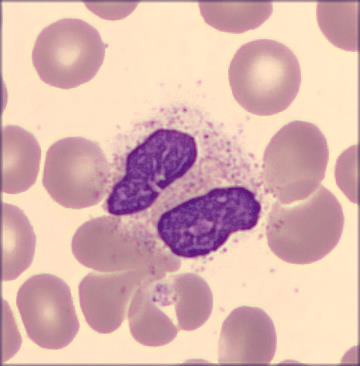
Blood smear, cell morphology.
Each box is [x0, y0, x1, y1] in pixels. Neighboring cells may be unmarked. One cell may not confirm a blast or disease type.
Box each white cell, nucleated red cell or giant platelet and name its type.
Lysed cell: [104, 105, 261, 261]